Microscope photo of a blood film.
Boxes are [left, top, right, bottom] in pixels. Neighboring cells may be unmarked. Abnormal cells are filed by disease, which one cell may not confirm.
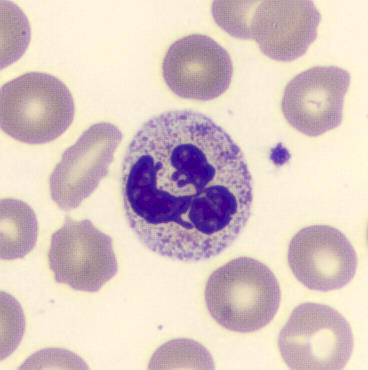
[118, 107, 258, 265]: neutrophil